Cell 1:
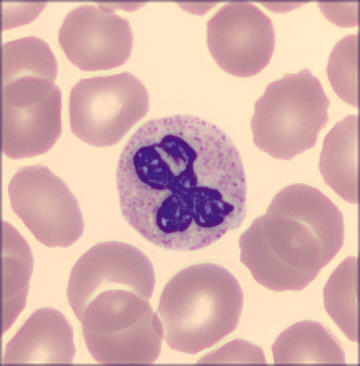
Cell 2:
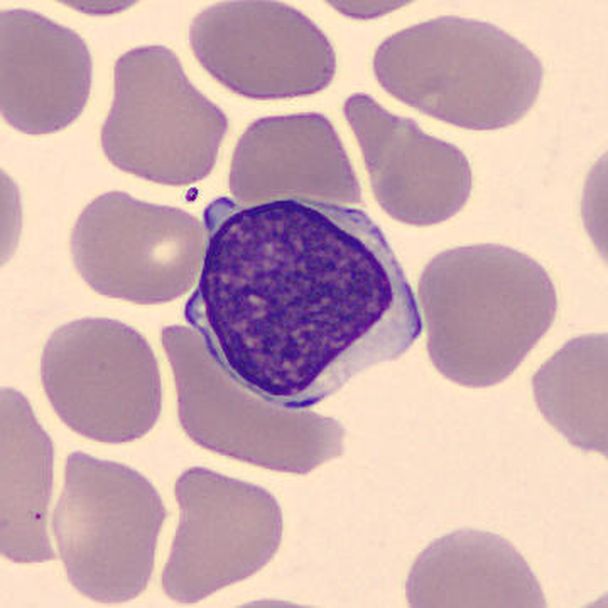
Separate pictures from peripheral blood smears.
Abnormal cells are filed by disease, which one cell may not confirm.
Cell 1: neutrophil
Cell 2: marginal zone lymphoma cell